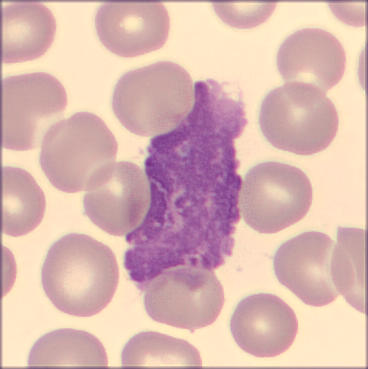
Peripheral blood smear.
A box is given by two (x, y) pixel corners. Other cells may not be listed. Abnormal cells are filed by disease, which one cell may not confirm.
Lysed cell: (126, 83)-(244, 294)